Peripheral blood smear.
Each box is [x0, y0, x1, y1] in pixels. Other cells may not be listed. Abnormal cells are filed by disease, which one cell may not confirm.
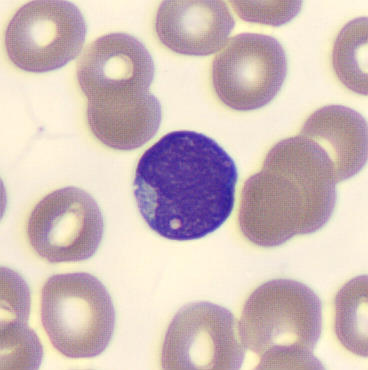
[130, 127, 240, 242]: undifferentiated blast